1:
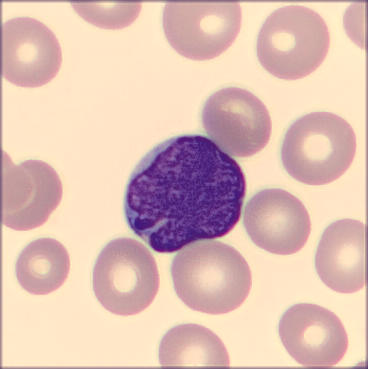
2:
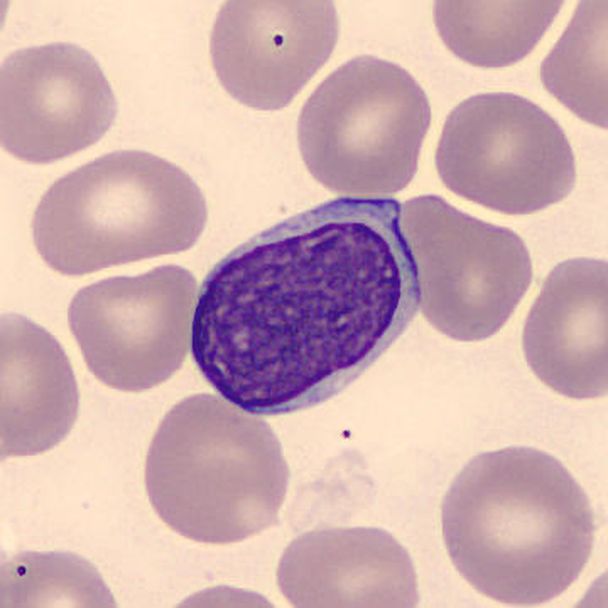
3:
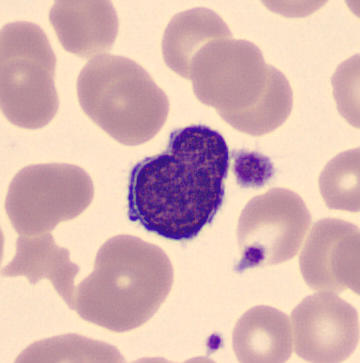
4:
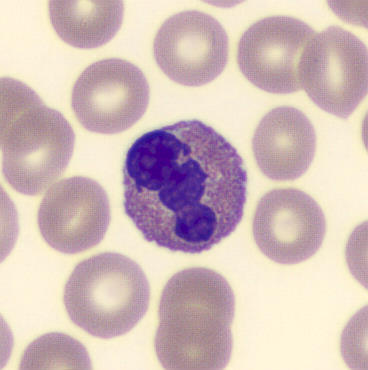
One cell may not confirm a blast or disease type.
Cells from blood smears; they may come from different patients.
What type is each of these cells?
1: lymphoblast
2: marginal zone lymphoma cell
3: marginal zone lymphoma cell
4: eosinophil